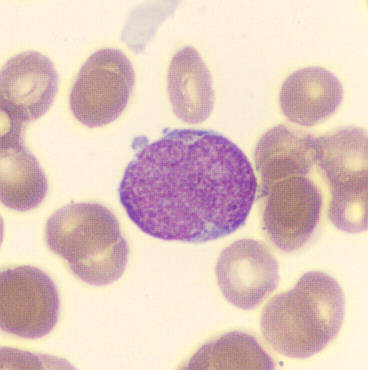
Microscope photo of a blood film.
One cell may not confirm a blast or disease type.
Cell type: acute promyelocytic leukemia (AML-M3) cell.